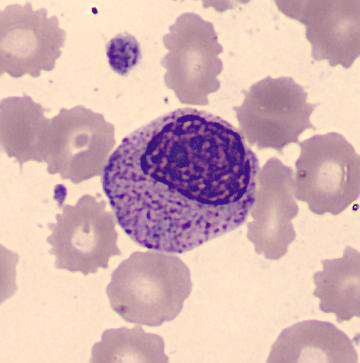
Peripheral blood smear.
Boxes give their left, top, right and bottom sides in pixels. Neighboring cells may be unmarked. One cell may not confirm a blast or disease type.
left=101, top=104, right=258, bottom=254: myelocyte